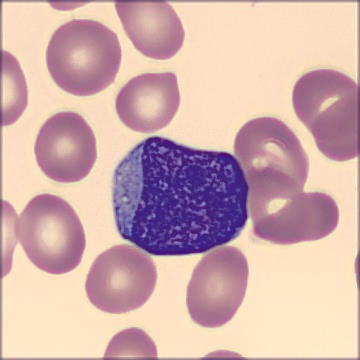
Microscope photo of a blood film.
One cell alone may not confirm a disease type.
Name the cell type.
Undifferentiated blast.